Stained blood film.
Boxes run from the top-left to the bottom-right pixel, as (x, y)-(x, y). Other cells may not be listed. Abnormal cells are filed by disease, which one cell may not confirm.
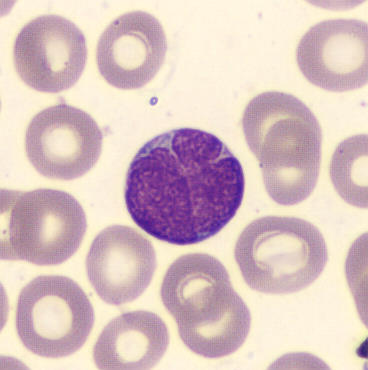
(122, 124)-(248, 249): mantle cell lymphoma cell